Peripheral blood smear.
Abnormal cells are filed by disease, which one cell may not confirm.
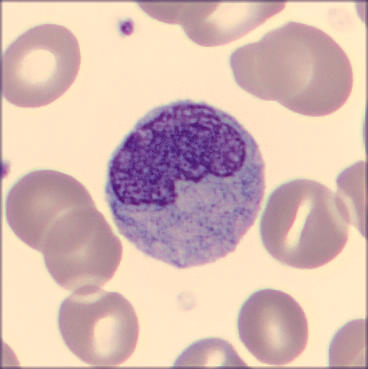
Cell type: monocyte.